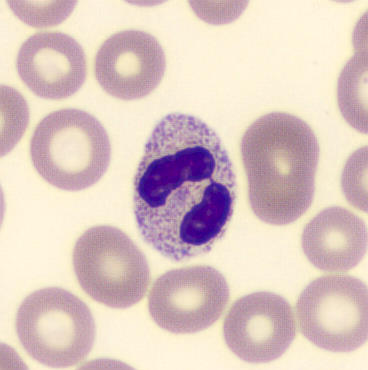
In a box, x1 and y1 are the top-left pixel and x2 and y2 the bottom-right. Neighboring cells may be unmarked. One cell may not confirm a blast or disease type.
Stained blood film.
x1=130 y1=111 x2=239 y2=262: neutrophil